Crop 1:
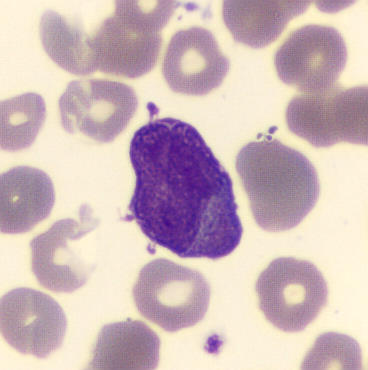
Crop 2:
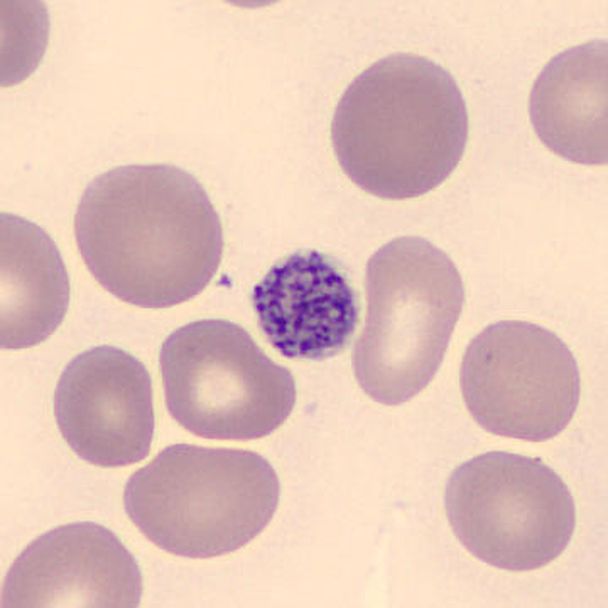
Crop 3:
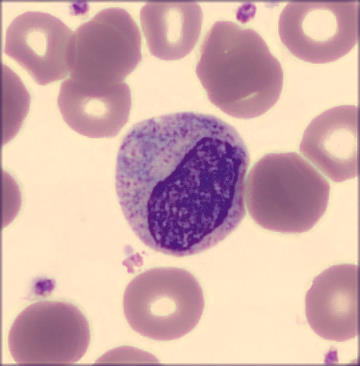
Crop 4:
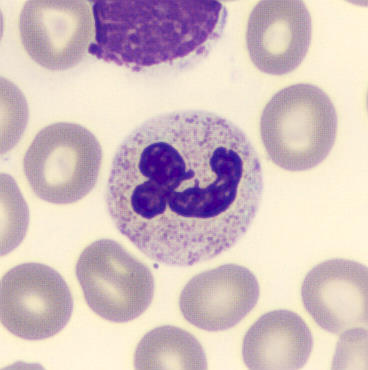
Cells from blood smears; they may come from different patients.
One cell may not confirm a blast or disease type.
Crop 1: acute promyelocytic leukemia (AML-M3) cell
Crop 2: giant platelet
Crop 3: myelocyte
Crop 4: neutrophil